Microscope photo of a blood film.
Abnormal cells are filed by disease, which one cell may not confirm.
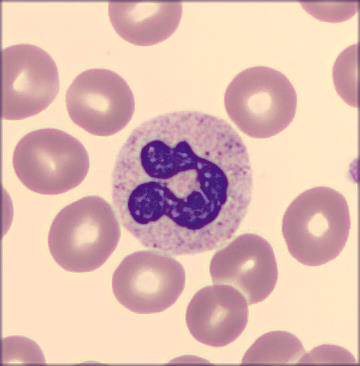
Cell type: neutrophil.